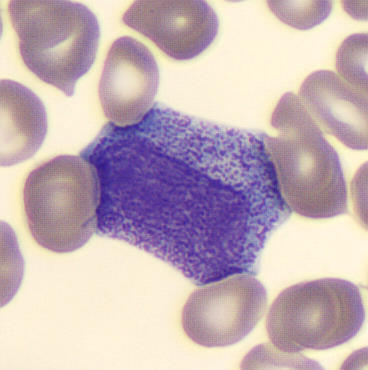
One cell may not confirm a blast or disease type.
Microscope photo of a blood film.
The cell is a promyelocyte.